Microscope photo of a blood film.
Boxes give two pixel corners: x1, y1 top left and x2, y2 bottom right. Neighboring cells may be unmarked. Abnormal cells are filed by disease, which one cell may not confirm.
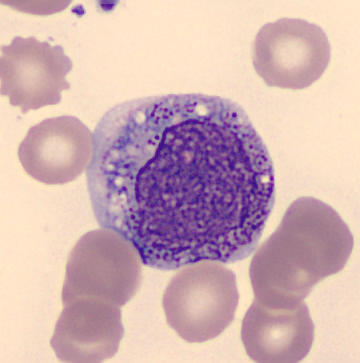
x1=83 y1=88 x2=278 y2=274: monocyte